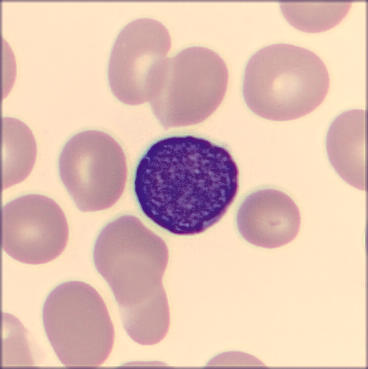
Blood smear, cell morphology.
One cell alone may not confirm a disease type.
Classified as a lymphoblast.